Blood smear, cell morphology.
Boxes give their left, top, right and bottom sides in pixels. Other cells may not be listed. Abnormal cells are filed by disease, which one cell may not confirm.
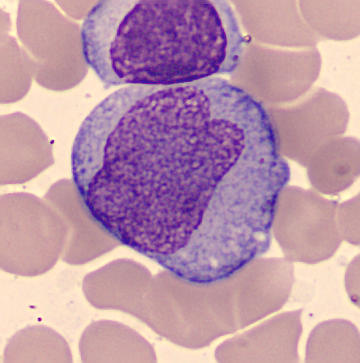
Monoblast: left=74, top=77, right=287, bottom=284
Lymphocyte: left=89, top=0, right=264, bottom=77